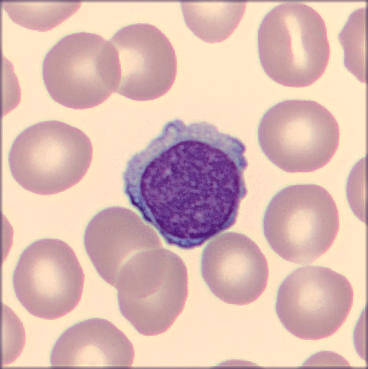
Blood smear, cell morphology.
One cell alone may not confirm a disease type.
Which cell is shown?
This is a lymphocyte.